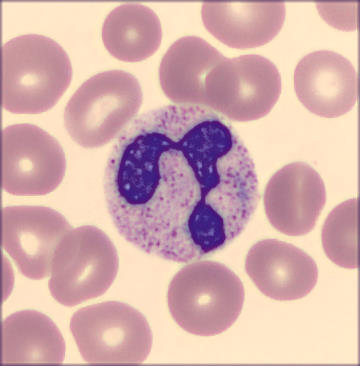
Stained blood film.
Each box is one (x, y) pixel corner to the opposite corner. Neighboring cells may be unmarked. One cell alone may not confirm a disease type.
(102, 103) to (258, 262): neutrophil